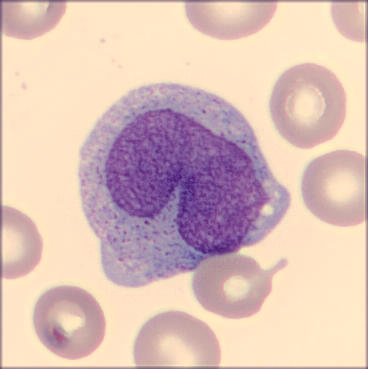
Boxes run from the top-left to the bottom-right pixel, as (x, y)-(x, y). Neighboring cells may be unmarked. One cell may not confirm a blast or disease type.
Stained blood film.
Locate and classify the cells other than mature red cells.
Monoblast: (78, 79)-(284, 290)